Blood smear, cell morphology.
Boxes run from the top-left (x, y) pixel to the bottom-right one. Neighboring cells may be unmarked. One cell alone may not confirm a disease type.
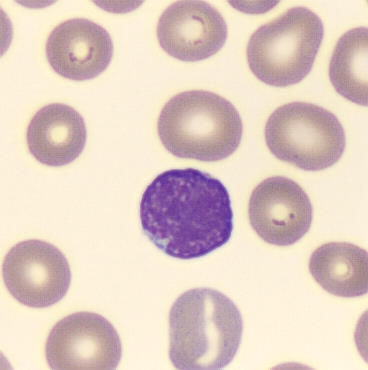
Follicular lymphoma cell: (136, 164) to (236, 260)